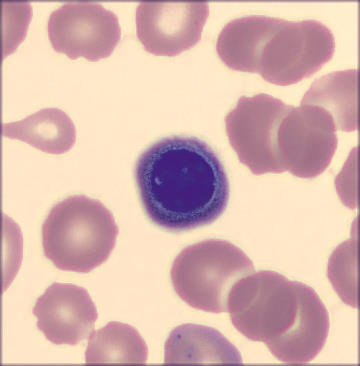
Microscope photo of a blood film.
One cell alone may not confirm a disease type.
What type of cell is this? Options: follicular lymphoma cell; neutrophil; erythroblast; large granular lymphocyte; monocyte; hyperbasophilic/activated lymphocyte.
This is an erythroblast.